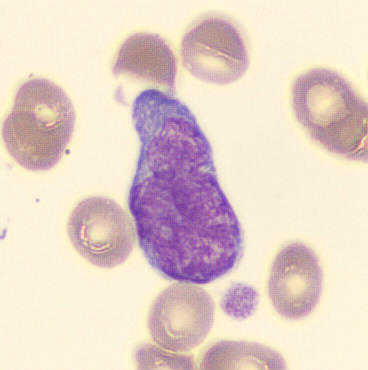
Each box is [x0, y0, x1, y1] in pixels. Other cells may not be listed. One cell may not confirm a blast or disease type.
Microscope photo of a blood film.
Acute promyelocytic leukemia (AML-M3) cell: [124, 87, 246, 287]